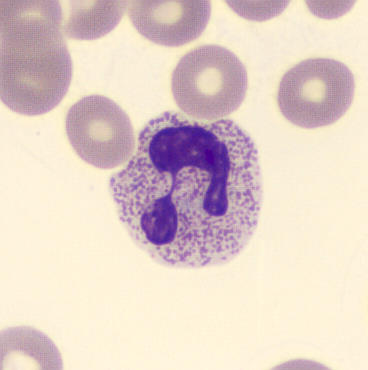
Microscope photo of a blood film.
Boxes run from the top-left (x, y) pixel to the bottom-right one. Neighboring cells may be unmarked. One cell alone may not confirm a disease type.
Neutrophil: (109, 108) to (266, 270)